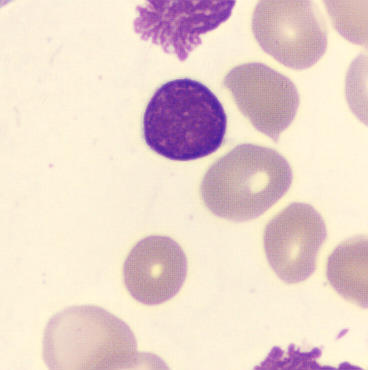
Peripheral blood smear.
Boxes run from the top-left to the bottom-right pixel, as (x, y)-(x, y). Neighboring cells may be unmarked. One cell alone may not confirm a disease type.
(140, 75)-(228, 163): follicular lymphoma cell